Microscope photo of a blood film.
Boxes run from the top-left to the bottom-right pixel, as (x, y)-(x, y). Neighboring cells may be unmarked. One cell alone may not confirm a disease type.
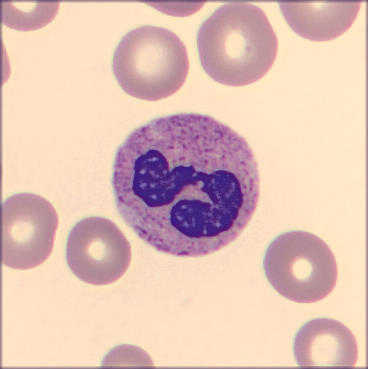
(110, 111)-(261, 261): neutrophil